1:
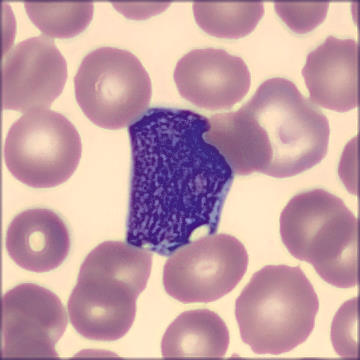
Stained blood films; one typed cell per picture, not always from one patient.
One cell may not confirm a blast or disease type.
Lymphoblast.
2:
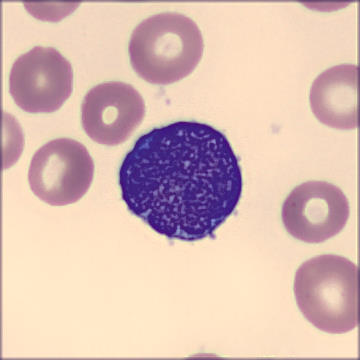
Undifferentiated blast.
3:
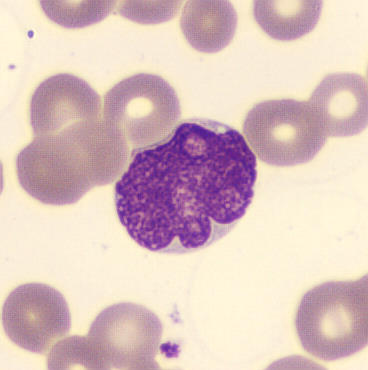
Myeloblast.